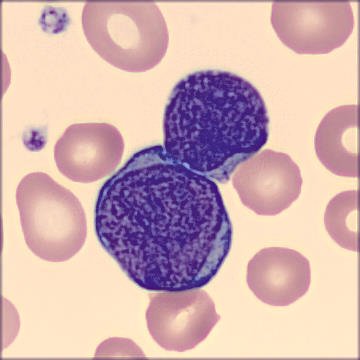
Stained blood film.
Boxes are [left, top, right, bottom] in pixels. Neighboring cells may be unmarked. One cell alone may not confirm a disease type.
Lymphoblast: [92, 145, 234, 292]
Lymphoblast: [162, 67, 270, 180]